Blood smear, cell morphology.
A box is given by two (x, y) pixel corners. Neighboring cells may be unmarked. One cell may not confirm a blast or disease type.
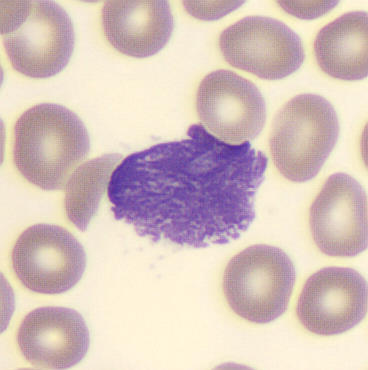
(107, 122)-(270, 251): lysed cell